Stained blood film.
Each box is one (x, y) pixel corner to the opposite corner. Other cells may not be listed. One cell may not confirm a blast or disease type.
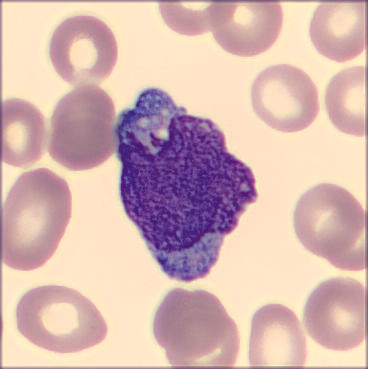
Acute promyelocytic leukemia (AML-M3) cell: (112, 86) to (256, 285)